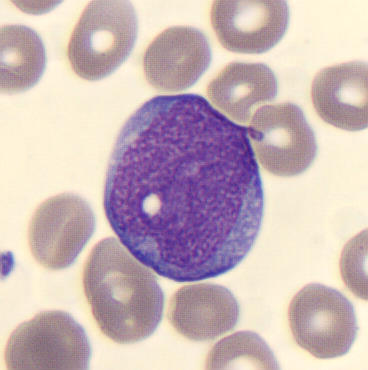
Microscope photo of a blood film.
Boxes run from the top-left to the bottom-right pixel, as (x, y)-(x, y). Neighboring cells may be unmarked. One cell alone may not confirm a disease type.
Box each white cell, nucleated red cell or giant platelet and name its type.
Myeloblast: (97, 88)-(267, 288)